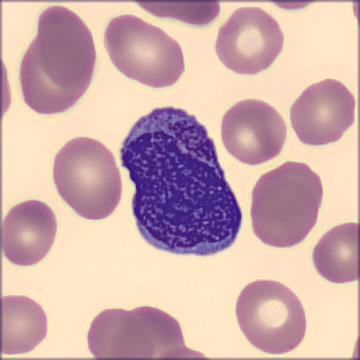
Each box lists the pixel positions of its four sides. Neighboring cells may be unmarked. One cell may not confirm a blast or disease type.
Peripheral blood smear.
Acute promyelocytic leukemia (AML-M3) cell: left=120, top=105, right=243, bottom=258